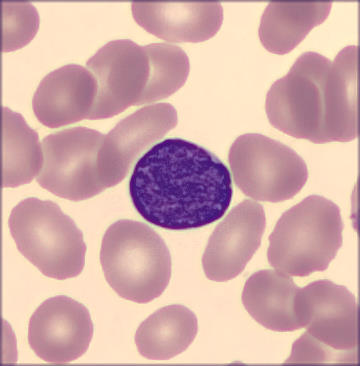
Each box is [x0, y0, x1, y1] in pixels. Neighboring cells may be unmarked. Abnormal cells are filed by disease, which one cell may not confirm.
Peripheral blood smear.
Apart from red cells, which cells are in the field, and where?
Lymphoblast: [129, 135, 233, 231]